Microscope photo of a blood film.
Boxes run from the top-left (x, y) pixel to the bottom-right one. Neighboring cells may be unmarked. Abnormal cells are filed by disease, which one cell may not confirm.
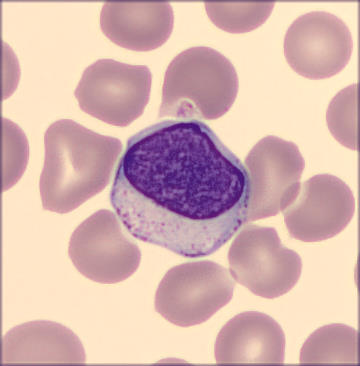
(108, 119) to (249, 259): large granular lymphocyte